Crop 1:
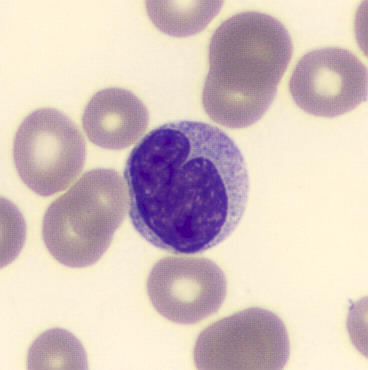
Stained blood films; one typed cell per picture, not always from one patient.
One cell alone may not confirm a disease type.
Metamyelocyte.
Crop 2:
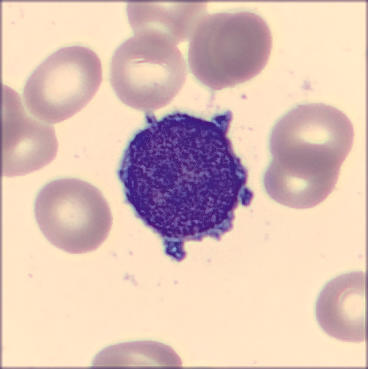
Acute promyelocytic leukemia (AML-M3) cell.
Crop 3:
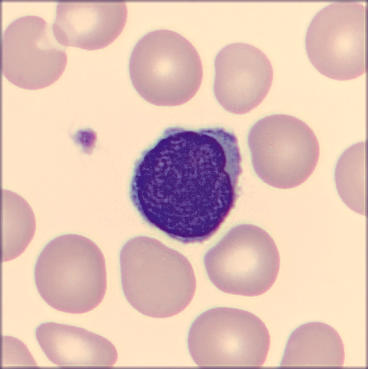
Sézary cell.